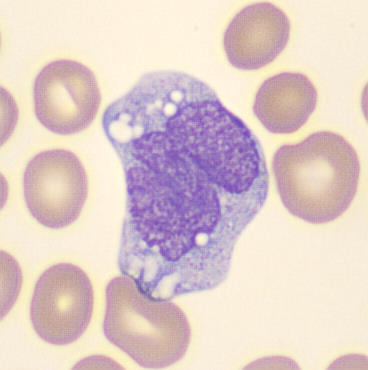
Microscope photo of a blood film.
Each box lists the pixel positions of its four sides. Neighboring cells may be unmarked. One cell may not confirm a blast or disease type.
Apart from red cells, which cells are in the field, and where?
Monocyte: left=99, top=62, right=274, bottom=302